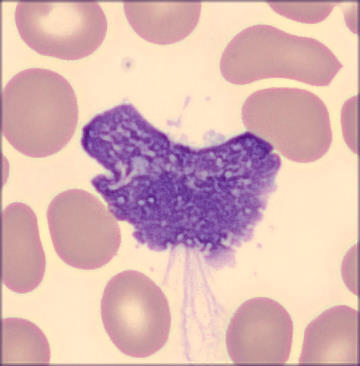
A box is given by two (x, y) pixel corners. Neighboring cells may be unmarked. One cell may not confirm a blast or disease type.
Blood smear, cell morphology.
Lysed cell: (80, 106)-(282, 271)